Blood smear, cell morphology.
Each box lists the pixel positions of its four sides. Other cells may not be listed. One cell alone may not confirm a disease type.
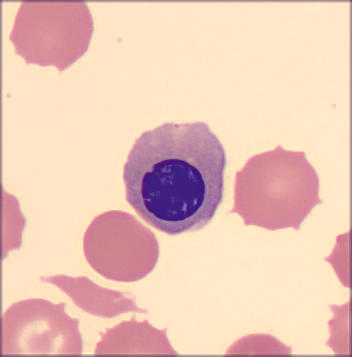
Erythroblast: left=123, top=120, right=227, bottom=236